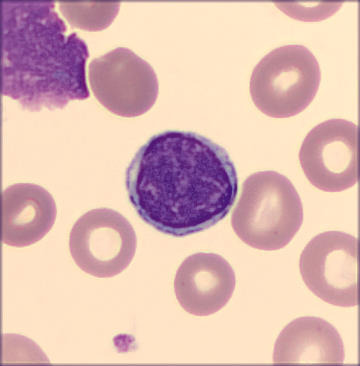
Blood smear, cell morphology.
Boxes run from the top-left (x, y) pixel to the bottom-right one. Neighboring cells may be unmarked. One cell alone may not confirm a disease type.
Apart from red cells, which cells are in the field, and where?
Lysed cell: (1, 0) to (112, 111)
Chronic lymphocytic leukemia cell: (124, 128) to (238, 237)